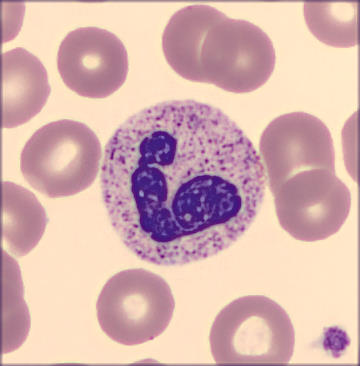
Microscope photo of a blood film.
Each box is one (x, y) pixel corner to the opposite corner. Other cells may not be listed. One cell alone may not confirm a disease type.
Neutrophil: (99, 97) to (265, 269)